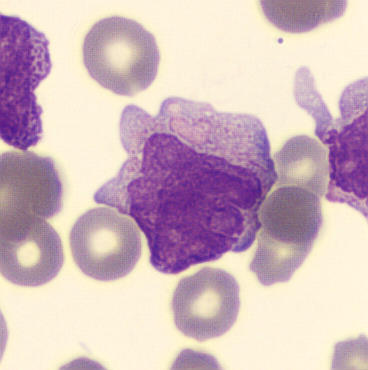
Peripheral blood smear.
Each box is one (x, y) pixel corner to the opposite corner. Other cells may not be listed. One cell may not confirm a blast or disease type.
Acute promyelocytic leukemia (AML-M3) cell: (105, 97) to (277, 275)